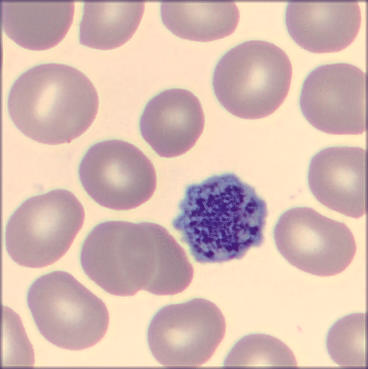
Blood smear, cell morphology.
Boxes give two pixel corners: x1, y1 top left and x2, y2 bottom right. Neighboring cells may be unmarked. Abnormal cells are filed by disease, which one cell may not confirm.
Giant platelet: x1=173 y1=169 x2=268 y2=265